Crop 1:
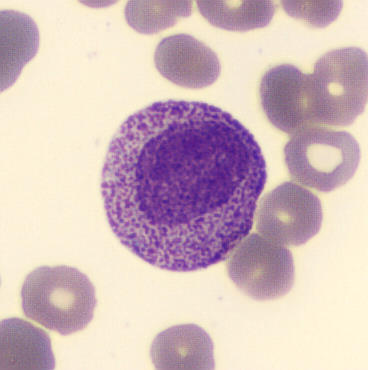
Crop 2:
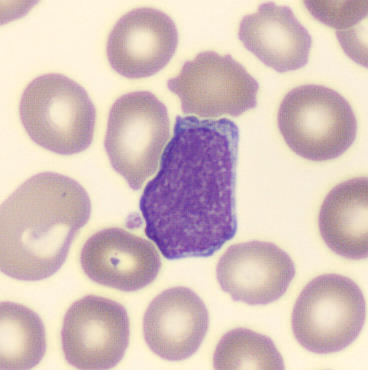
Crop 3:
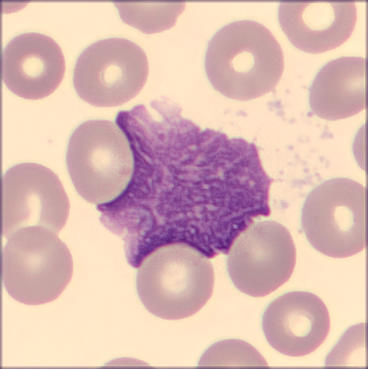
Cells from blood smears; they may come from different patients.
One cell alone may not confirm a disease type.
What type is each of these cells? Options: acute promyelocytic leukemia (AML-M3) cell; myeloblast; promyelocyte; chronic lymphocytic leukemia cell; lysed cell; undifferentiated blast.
Crop 1: acute promyelocytic leukemia (AML-M3) cell
Crop 2: undifferentiated blast
Crop 3: lysed cell